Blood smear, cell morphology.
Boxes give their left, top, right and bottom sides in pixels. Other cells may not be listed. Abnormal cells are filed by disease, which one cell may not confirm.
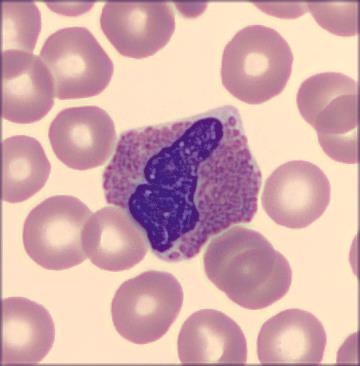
Eosinophil: left=102, top=106, right=262, bottom=262